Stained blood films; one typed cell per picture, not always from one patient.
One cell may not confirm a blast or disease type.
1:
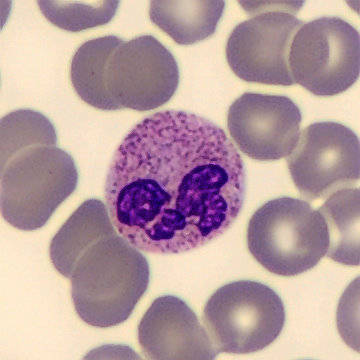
Neutrophil.
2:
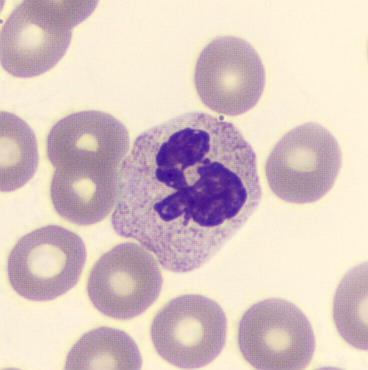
Neutrophil.
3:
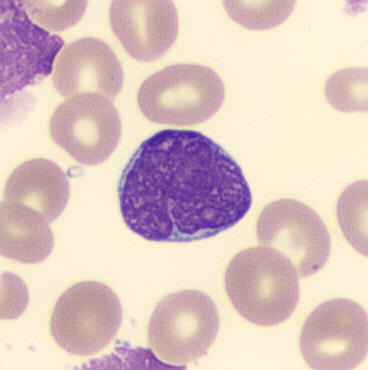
Mantle cell lymphoma cell.
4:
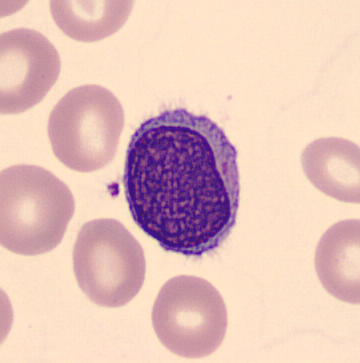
Marginal zone lymphoma cell.